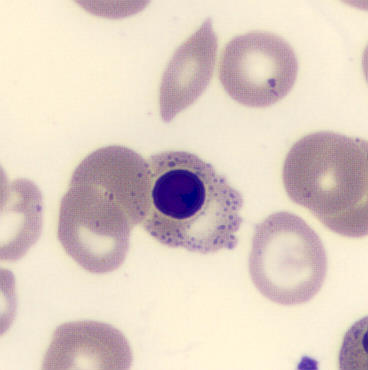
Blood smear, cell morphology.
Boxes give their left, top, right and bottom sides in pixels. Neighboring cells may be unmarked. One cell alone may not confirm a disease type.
left=144, top=148, right=242, bottom=255: erythroblast